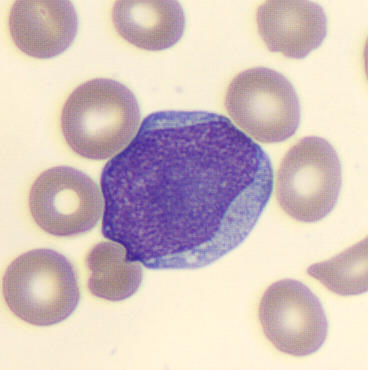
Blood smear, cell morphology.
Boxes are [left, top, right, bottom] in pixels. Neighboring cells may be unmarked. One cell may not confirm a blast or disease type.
[94, 105, 276, 271]: myeloblast